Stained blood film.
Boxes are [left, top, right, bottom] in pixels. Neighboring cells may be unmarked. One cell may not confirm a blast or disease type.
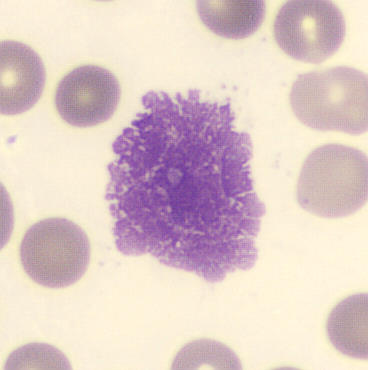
[100, 82, 266, 285]: lysed cell